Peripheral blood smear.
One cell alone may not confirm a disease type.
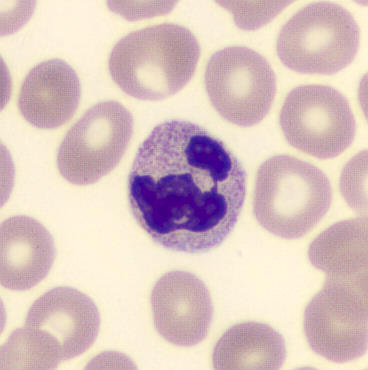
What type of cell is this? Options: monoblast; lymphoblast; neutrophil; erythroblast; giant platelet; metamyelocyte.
Neutrophil.